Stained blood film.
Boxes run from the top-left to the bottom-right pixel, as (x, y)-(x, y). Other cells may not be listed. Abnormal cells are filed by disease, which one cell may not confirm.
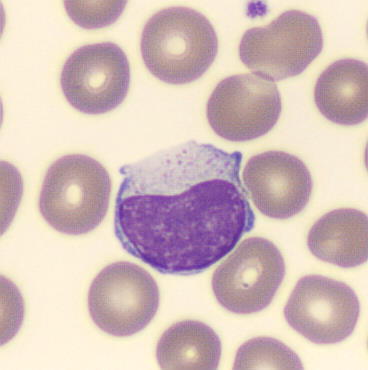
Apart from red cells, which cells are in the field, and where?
Large granular lymphocyte: (109, 139)-(254, 279)